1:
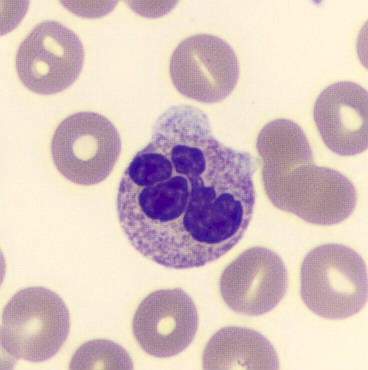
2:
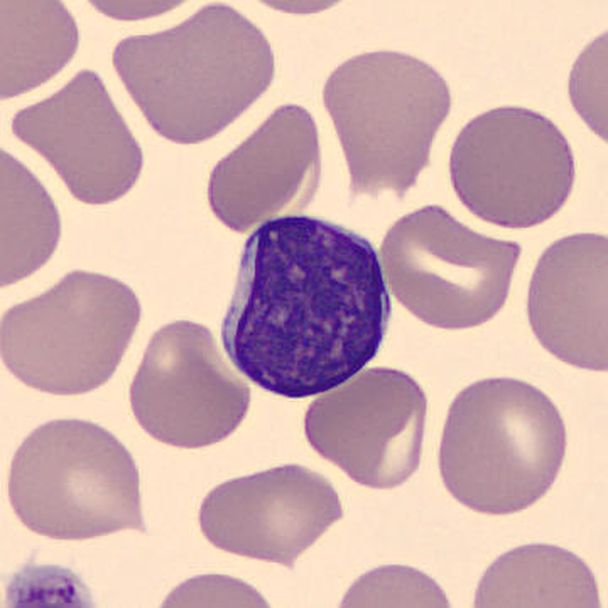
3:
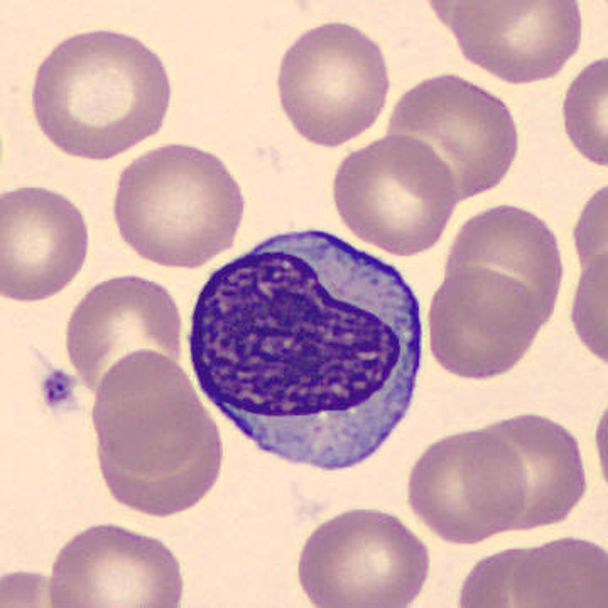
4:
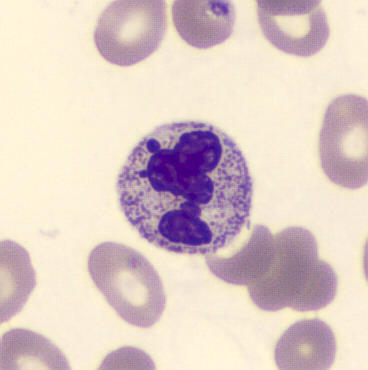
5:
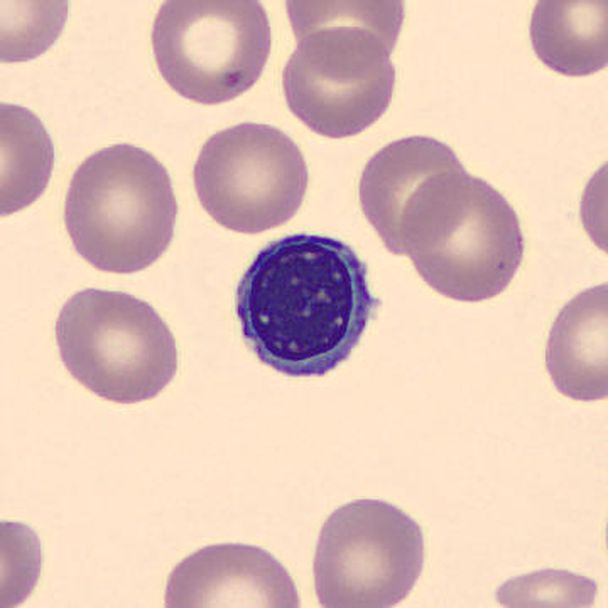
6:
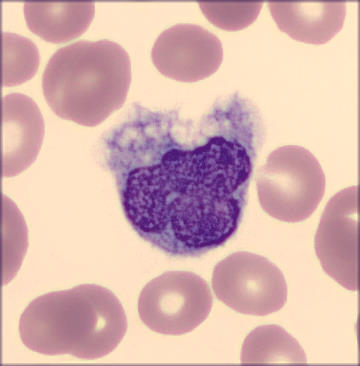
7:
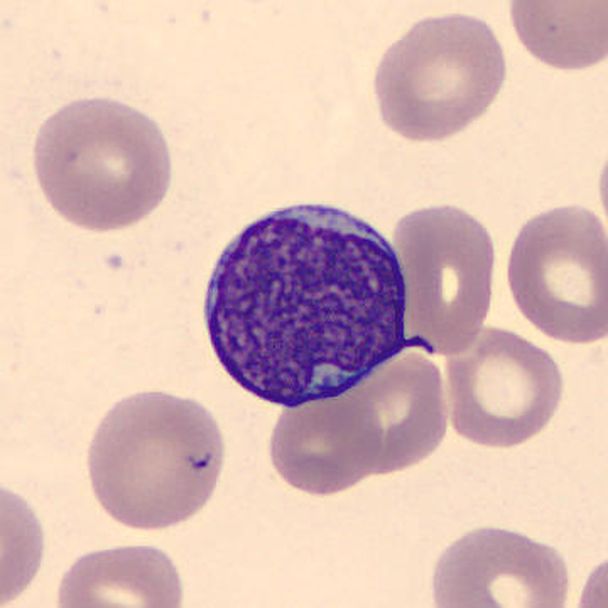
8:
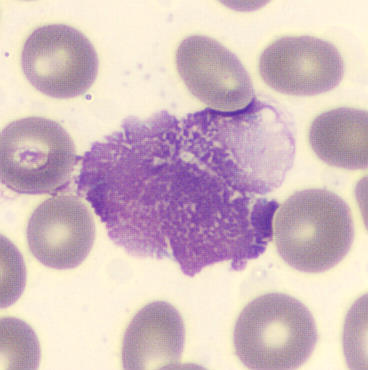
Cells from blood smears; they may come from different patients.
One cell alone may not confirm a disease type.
1: neutrophil
2: chronic lymphocytic leukemia cell
3: marginal zone lymphoma cell
4: neutrophil
5: erythroblast
6: monocyte
7: lymphocyte
8: lysed cell